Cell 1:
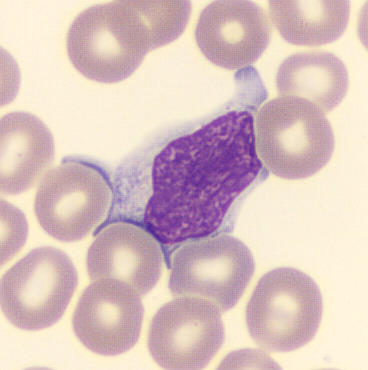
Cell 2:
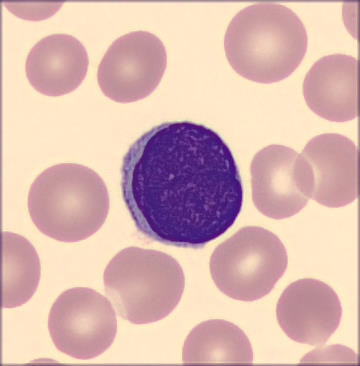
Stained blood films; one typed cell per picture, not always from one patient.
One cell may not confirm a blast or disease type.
Cell 1: lymphocyte
Cell 2: Sézary cell